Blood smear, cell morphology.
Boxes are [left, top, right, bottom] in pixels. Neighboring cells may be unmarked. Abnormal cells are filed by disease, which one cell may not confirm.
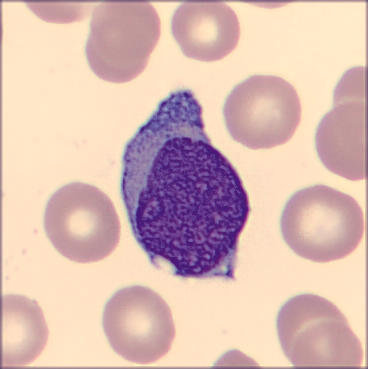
Myeloblast: [117, 89, 250, 284]